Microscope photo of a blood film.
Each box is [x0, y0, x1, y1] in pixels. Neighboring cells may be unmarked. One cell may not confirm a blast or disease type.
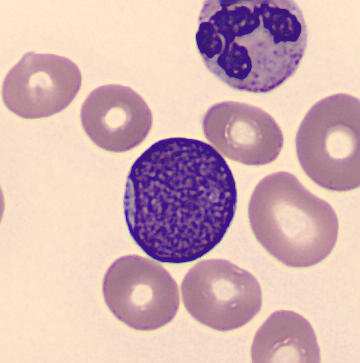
[122, 135, 238, 263]: myelocyte
[192, 0, 310, 92]: neutrophil